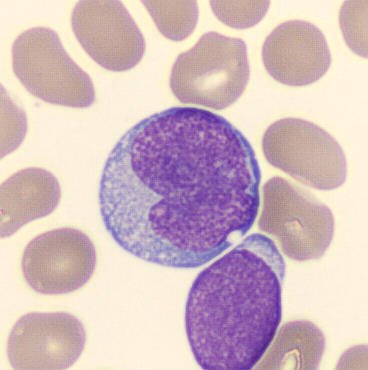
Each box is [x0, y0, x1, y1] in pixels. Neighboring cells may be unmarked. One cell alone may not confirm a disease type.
Stained blood film.
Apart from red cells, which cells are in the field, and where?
Monoblast: [96, 103, 263, 273]
Monoblast: [174, 239, 281, 365]